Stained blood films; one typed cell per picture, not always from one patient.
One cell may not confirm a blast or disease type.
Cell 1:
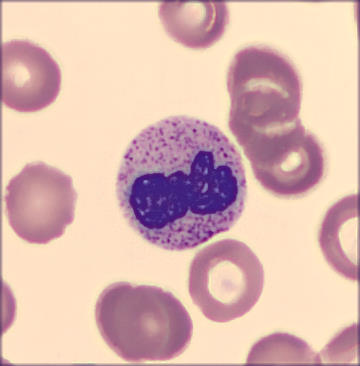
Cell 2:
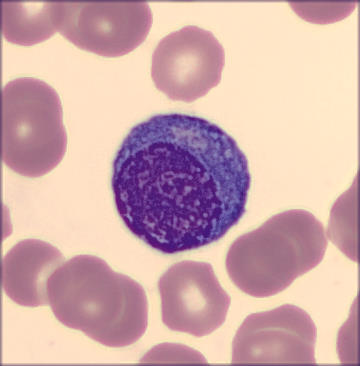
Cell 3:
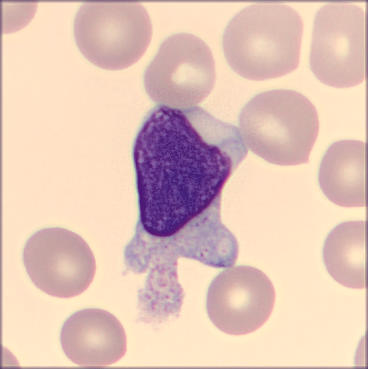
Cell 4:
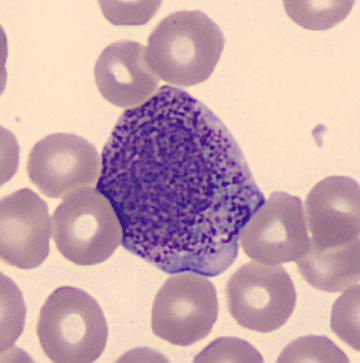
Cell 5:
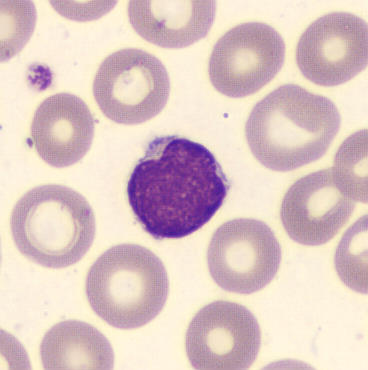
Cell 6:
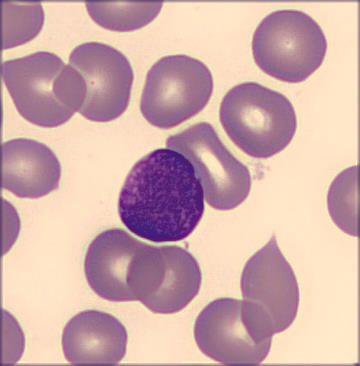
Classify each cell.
Cell 1: neutrophil
Cell 2: hyperbasophilic/activated lymphocyte
Cell 3: large granular lymphocyte
Cell 4: promyelocyte
Cell 5: mantle cell lymphoma cell
Cell 6: follicular lymphoma cell